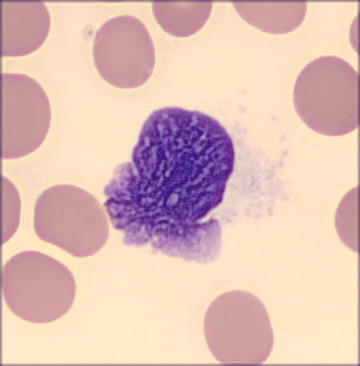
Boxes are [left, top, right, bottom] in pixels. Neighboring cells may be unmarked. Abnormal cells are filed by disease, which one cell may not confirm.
Stained blood film.
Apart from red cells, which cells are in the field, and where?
Lysed cell: [103, 104, 237, 264]